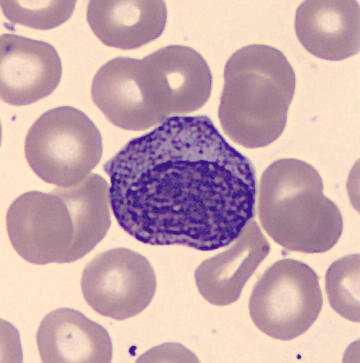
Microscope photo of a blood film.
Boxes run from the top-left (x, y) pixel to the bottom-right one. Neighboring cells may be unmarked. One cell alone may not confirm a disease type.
(103, 114) to (258, 253): promyelocyte